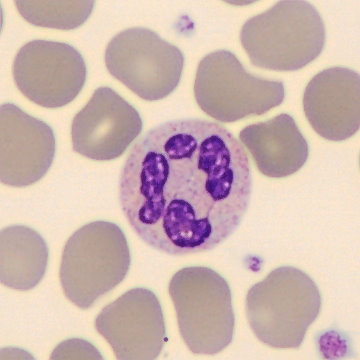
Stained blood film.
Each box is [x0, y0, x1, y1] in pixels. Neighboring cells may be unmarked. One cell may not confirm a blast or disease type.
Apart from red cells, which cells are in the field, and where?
Neutrophil: [117, 115, 254, 257]